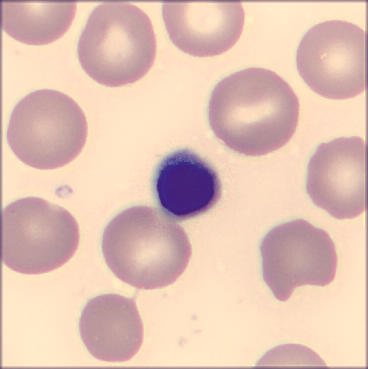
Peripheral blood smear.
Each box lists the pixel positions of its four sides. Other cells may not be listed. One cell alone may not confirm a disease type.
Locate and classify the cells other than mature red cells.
Erythroblast: left=152, top=146, right=220, bottom=219